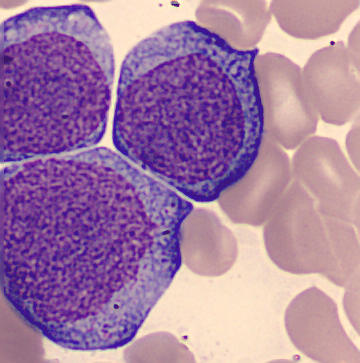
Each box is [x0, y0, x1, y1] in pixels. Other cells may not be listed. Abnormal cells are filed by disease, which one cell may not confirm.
Blood smear, cell morphology.
Monoblast: [0, 4, 115, 161]
Monoblast: [2, 141, 187, 351]
Monoblast: [111, 20, 264, 204]
3 cells are marked: monoblast (3).